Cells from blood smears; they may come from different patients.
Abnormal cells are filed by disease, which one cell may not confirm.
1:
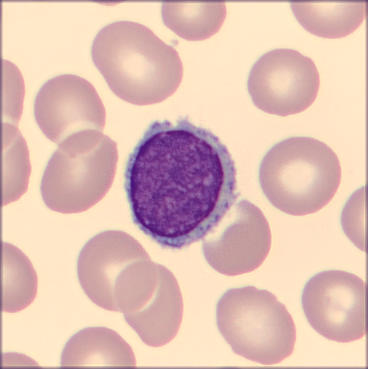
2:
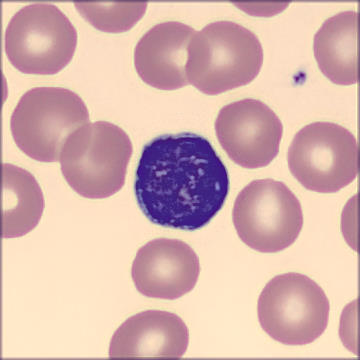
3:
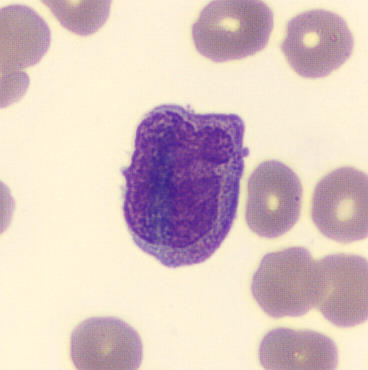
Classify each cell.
1: lymphocyte
2: chronic lymphocytic leukemia cell
3: acute promyelocytic leukemia (AML-M3) cell